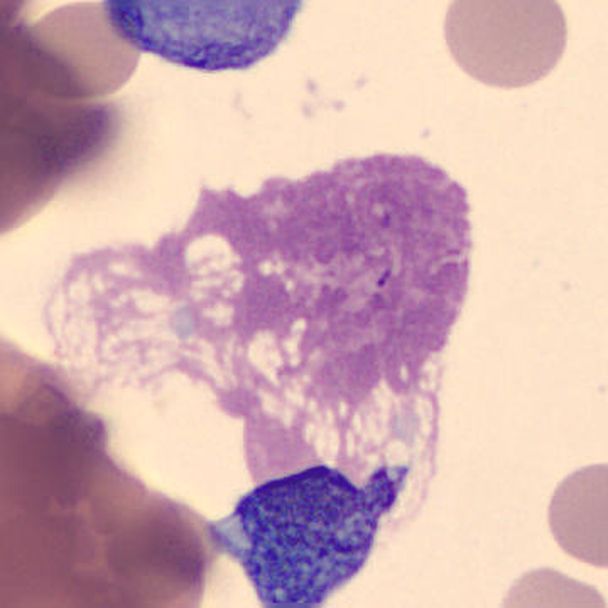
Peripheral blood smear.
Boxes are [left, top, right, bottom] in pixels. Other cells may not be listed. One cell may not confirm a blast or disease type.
[52, 145, 508, 445]: lysed cell